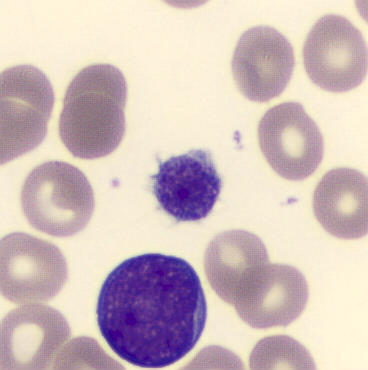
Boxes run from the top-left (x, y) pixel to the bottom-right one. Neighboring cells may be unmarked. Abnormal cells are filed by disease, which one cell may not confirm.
Stained blood film.
Giant platelet: (149, 145) to (224, 225)